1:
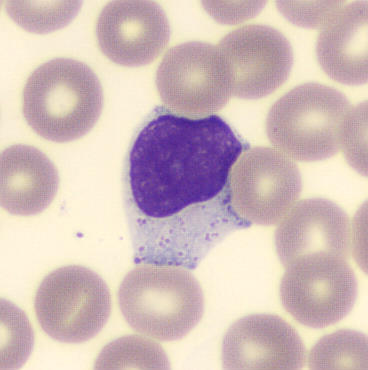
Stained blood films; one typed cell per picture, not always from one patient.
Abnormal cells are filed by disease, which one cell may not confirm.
Large granular lymphocyte.
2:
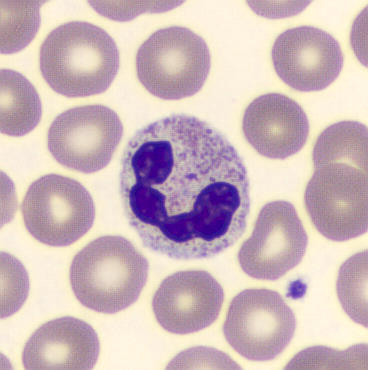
Neutrophil.